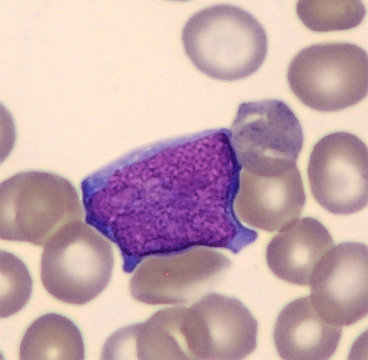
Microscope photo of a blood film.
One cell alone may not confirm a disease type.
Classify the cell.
The cell is an undifferentiated blast.